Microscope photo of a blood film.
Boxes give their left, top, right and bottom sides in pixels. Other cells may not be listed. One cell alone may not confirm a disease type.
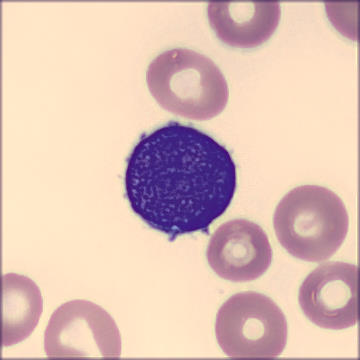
Undifferentiated blast: left=123, top=121, right=238, bottom=238